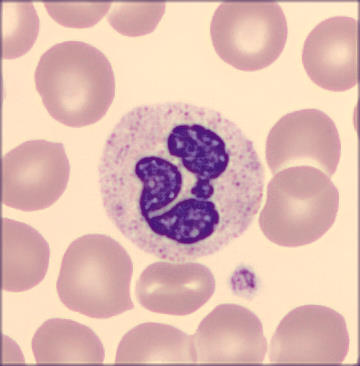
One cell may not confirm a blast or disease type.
Blood smear, cell morphology.
The cell is a neutrophil.